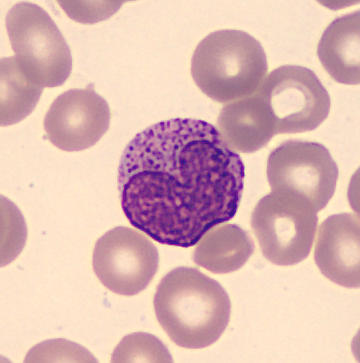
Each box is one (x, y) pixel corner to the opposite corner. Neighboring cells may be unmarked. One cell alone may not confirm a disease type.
Peripheral blood smear.
(115, 116) to (246, 249): metamyelocyte